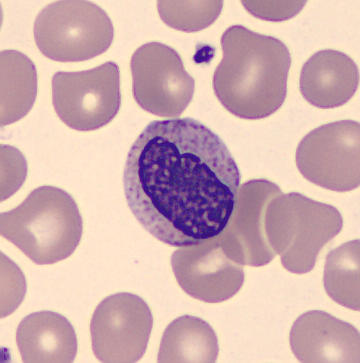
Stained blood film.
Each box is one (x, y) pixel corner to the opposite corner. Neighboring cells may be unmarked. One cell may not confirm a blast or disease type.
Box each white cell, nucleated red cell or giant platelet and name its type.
Metamyelocyte: (121, 116) to (240, 247)